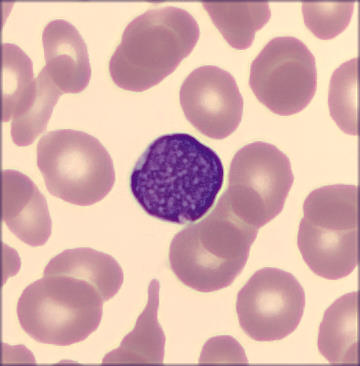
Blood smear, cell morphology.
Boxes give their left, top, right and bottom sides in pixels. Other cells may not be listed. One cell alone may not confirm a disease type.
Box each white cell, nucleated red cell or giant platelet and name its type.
Lymphoblast: left=127, top=132, right=223, bottom=224